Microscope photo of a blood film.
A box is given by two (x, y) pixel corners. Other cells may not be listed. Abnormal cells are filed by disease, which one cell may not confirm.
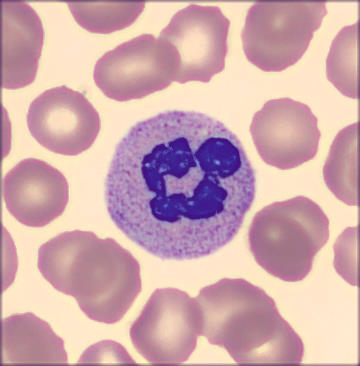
Neutrophil: (101, 108)-(256, 262)